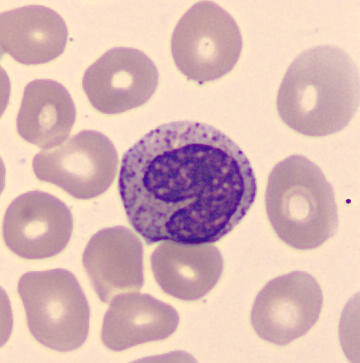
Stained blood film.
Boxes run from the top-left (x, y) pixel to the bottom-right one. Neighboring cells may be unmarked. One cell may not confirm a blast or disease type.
Metamyelocyte: (117, 117) to (257, 249)